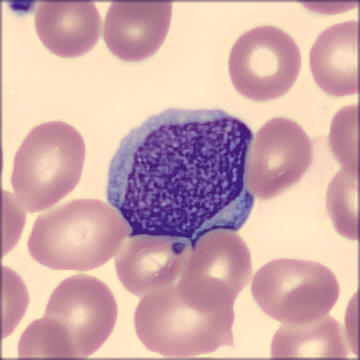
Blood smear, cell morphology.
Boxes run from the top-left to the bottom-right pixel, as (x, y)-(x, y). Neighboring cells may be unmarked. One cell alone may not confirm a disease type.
Undifferentiated blast: (106, 103)-(256, 239)